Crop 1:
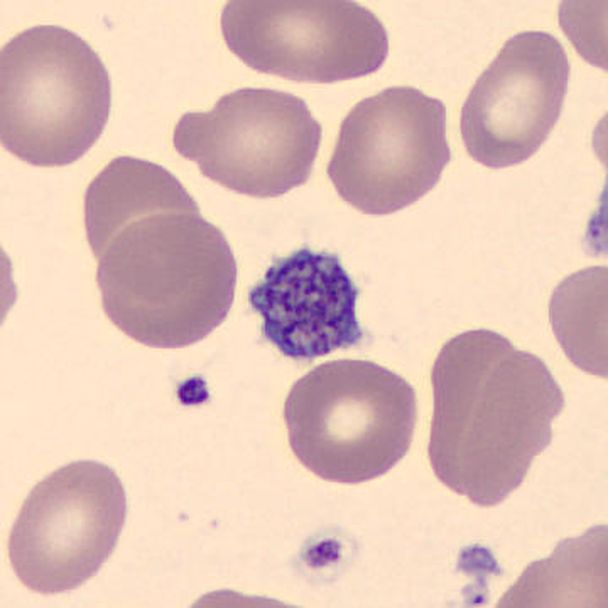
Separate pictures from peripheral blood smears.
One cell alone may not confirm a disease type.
Giant platelet.
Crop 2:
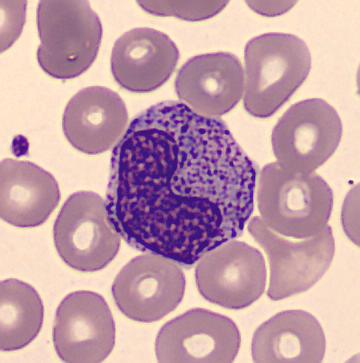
Metamyelocyte.
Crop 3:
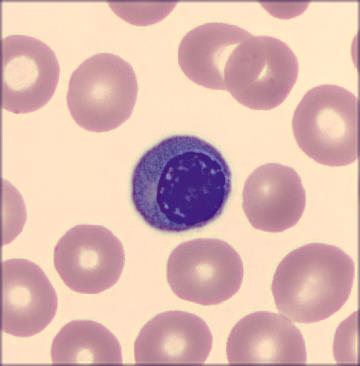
Erythroblast.